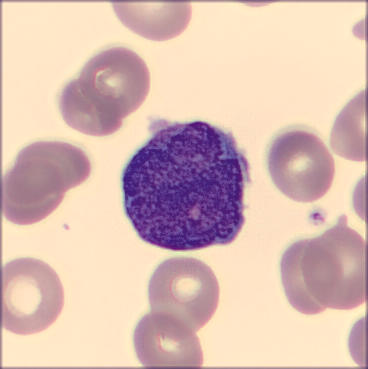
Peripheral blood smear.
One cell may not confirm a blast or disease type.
This is an acute promyelocytic leukemia (AML-M3) cell.